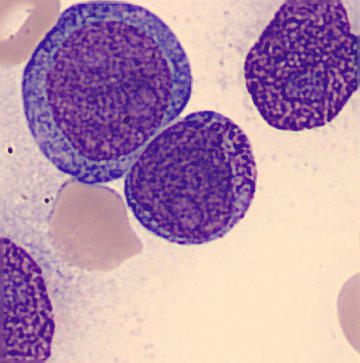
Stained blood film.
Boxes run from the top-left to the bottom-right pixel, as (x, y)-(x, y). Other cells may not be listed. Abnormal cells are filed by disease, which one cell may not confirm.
Monoblast: (19, 3)-(191, 181)
Monoblast: (122, 124)-(300, 259)